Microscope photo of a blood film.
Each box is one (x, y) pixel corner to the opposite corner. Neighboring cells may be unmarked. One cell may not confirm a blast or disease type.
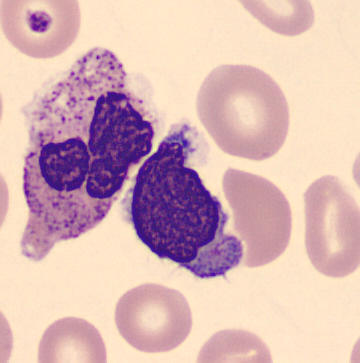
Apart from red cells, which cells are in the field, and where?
Neutrophil: (9, 35) to (149, 252)
Lymphocyte: (122, 118) to (257, 262)